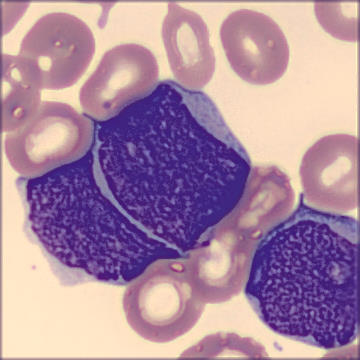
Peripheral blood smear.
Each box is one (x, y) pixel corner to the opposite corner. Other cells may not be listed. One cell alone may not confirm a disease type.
Undifferentiated blast: (32, 145) to (169, 292)
Undifferentiated blast: (105, 85) to (264, 229)
Undifferentiated blast: (242, 205) to (359, 351)
3 cells are marked: undifferentiated blast (3).